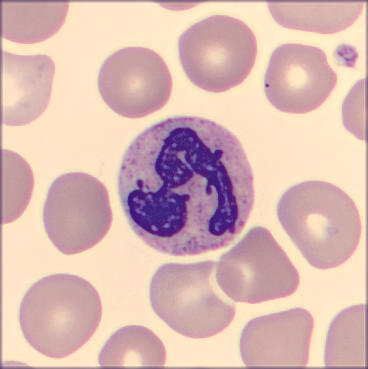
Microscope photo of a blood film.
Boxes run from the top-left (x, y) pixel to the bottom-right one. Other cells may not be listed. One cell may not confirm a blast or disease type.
Neutrophil: (115, 115) to (255, 260)